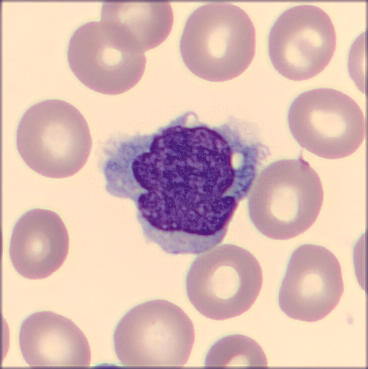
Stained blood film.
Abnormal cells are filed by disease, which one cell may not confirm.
Cell type: chronic lymphocytic leukemia cell.